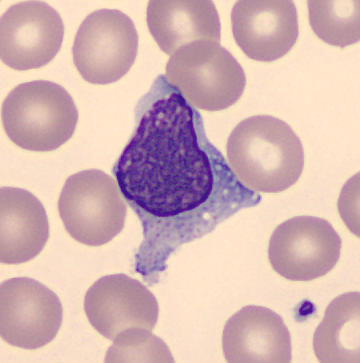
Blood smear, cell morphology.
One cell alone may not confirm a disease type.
Hyperbasophilic/activated lymphocyte.